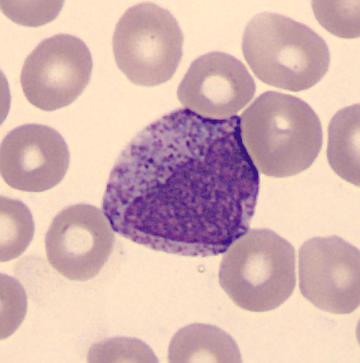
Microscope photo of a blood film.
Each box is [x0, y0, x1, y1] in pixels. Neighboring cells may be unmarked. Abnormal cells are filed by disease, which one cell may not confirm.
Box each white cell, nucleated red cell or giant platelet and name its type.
Myelocyte: [100, 106, 261, 258]